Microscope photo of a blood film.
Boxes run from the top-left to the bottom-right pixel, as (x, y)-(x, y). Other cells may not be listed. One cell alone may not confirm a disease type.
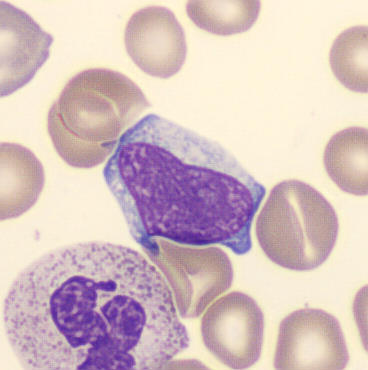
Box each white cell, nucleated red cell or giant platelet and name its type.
Neutrophil: (4, 236)-(215, 364)
Hyperbasophilic/activated lymphocyte: (102, 112)-(266, 263)